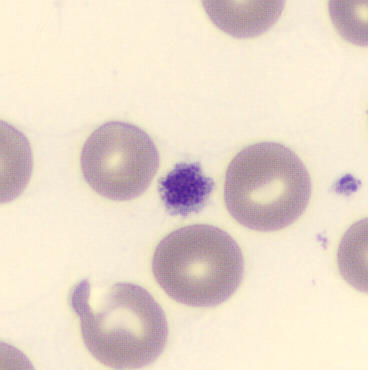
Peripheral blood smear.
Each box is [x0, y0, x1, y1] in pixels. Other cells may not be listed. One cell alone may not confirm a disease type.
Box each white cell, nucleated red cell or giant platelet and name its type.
Giant platelet: [158, 149, 235, 228]